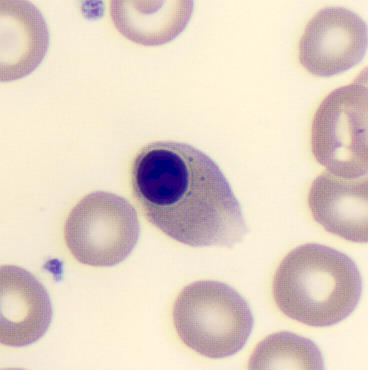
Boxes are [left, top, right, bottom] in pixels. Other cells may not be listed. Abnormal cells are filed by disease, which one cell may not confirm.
Peripheral blood smear.
Erythroblast: [131, 135, 246, 251]